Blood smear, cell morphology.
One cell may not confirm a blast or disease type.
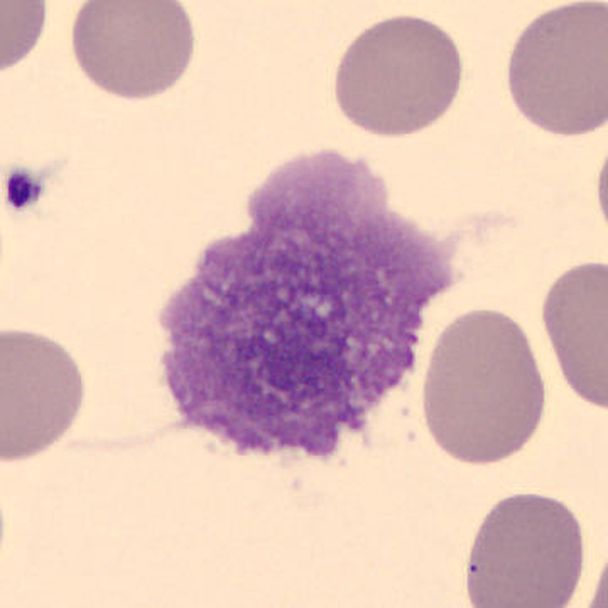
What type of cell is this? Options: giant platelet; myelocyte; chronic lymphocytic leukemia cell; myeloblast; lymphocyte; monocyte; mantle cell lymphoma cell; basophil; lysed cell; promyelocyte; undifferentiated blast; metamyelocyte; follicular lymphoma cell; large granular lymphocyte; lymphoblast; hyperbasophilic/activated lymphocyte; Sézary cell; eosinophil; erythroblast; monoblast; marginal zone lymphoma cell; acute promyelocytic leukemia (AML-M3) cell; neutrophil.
This is a lysed cell.